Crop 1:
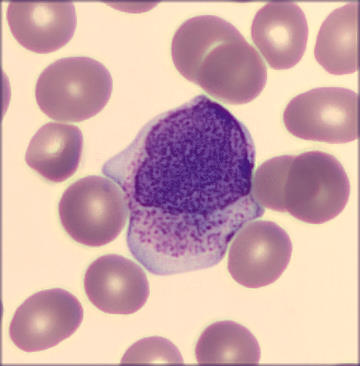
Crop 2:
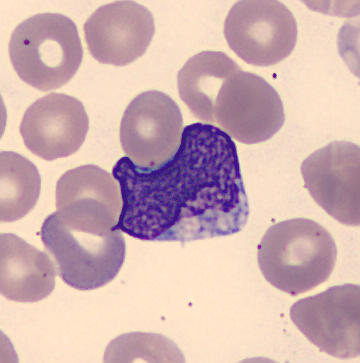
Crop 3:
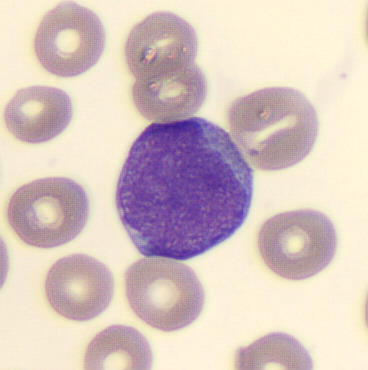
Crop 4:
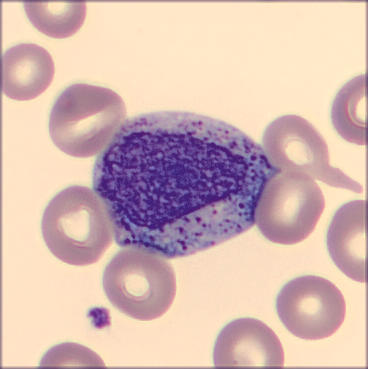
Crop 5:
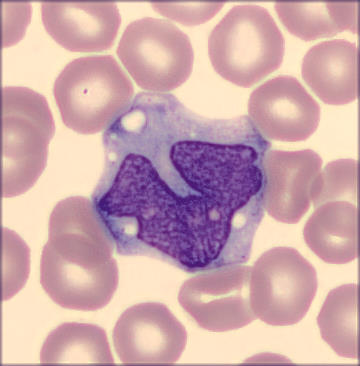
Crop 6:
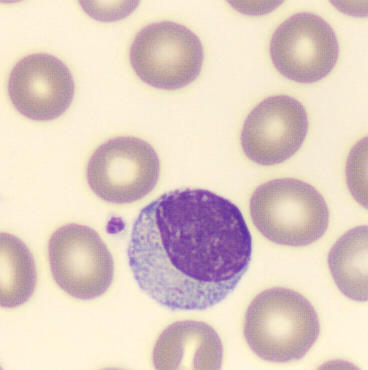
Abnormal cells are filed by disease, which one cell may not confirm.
Stained blood films; one typed cell per picture, not always from one patient.
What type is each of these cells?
Crop 1: myeloblast
Crop 2: undifferentiated blast
Crop 3: myeloblast
Crop 4: myelocyte
Crop 5: monocyte
Crop 6: large granular lymphocyte